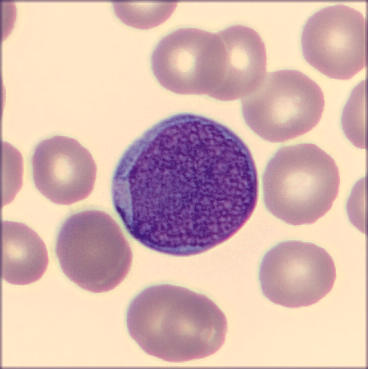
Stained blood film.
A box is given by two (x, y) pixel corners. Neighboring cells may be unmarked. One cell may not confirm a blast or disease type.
Myeloblast: (109, 109)-(259, 256)